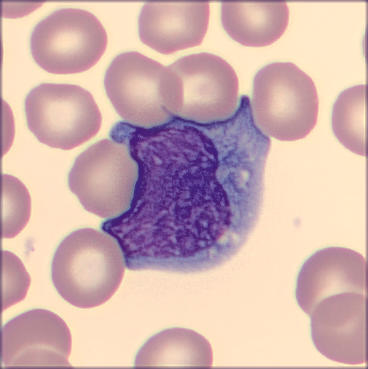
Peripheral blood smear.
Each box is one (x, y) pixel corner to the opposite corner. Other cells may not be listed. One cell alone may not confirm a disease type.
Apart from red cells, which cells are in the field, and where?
Hyperbasophilic/activated lymphocyte: (95, 100) to (270, 275)